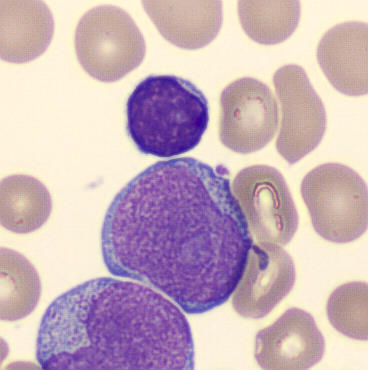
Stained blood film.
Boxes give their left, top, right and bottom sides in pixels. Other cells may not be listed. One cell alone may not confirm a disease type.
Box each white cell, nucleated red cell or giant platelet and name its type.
3 cells are marked: monoblast (2) and lymphocyte (1).
Monoblast: left=27, top=285, right=218, bottom=370
Monoblast: left=97, top=154, right=254, bottom=315
Lymphocyte: left=123, top=71, right=213, bottom=160